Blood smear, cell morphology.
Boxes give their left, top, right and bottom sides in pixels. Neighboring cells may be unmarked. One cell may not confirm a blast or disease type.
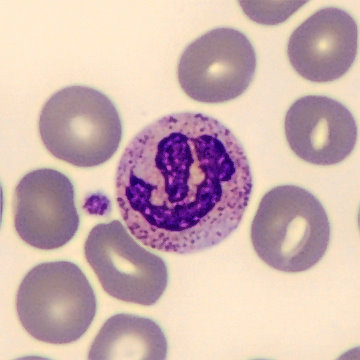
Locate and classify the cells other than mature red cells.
Neutrophil: left=114, top=110, right=255, bottom=255